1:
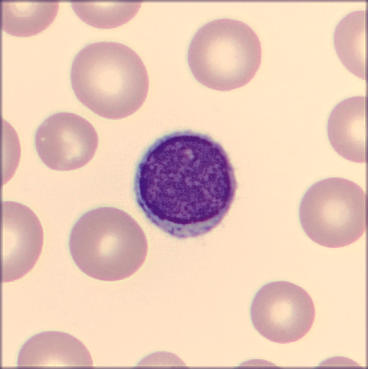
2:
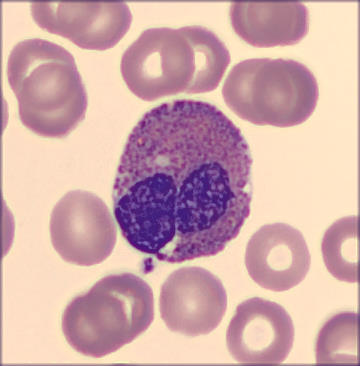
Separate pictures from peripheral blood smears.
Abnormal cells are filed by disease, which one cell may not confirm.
1: marginal zone lymphoma cell
2: eosinophil